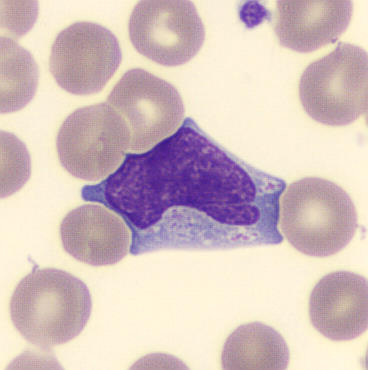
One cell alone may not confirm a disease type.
Blood smear, cell morphology.
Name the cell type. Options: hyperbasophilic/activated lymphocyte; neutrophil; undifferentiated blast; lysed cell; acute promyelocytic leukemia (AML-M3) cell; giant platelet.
This is a hyperbasophilic/activated lymphocyte.